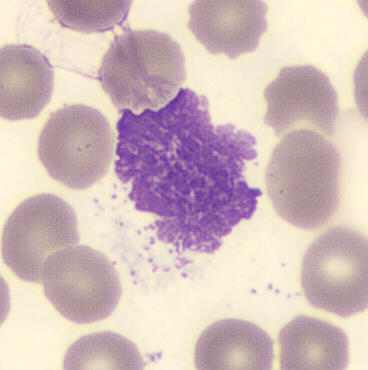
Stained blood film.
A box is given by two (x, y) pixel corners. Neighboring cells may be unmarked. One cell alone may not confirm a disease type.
(112, 85)-(260, 255): lysed cell